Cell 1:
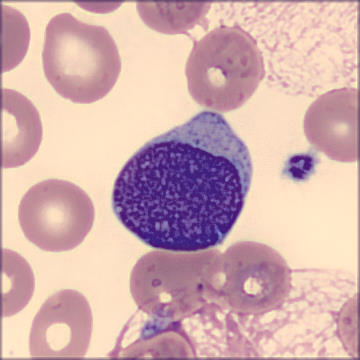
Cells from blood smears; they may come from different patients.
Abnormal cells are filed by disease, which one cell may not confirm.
Undifferentiated blast.
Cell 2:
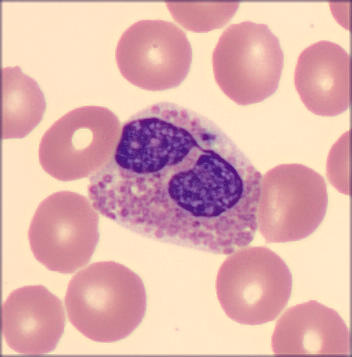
Eosinophil.
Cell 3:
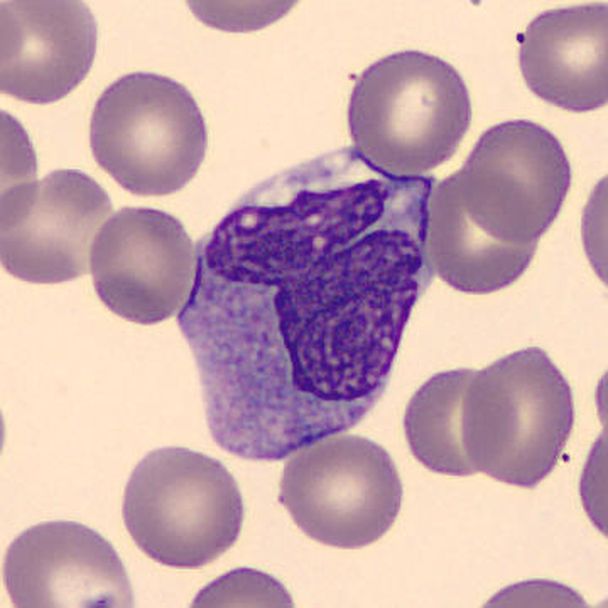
Monocyte.
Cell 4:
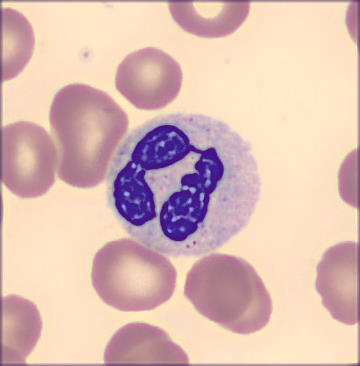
Neutrophil.